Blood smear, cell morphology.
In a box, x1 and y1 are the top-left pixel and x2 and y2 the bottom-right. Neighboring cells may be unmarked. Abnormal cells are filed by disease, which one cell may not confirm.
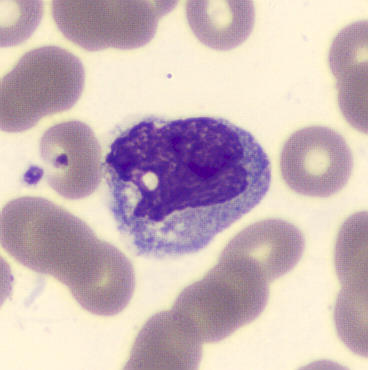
x1=103 y1=109 x2=274 y2=260: monocyte